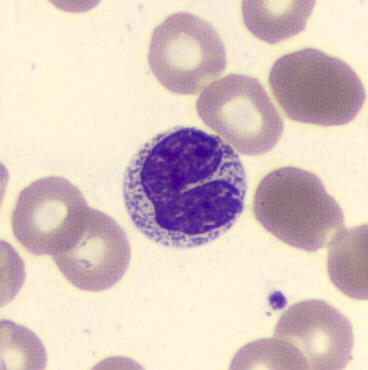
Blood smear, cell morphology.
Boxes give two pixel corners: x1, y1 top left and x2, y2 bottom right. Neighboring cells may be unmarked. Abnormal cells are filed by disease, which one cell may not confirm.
Metamyelocyte: x1=121 y1=123 x2=249 y2=251